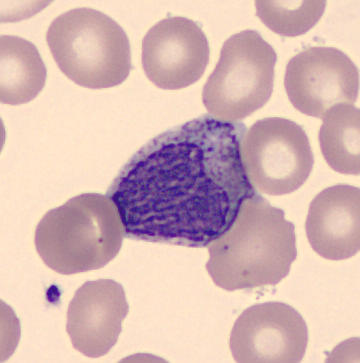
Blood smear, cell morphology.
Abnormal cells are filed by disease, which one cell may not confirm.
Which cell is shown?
This is a myelocyte.